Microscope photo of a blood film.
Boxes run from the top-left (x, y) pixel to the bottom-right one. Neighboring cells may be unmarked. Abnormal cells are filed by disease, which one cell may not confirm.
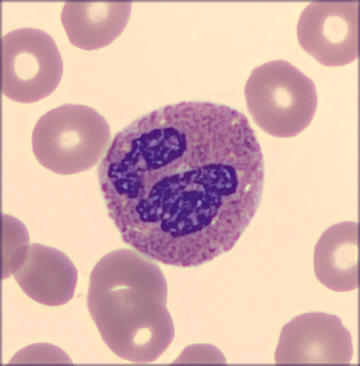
(97, 99) to (266, 270): eosinophil